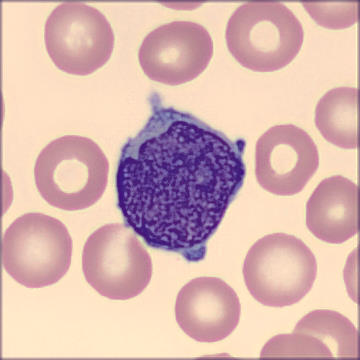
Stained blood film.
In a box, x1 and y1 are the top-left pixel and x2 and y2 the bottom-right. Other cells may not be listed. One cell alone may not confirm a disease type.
x1=112 y1=105 x2=247 y2=258: undifferentiated blast